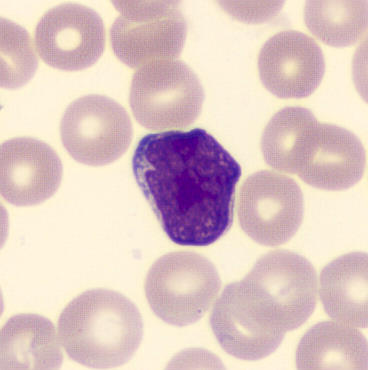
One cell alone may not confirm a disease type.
Microscope photo of a blood film.
Classified as a follicular lymphoma cell.